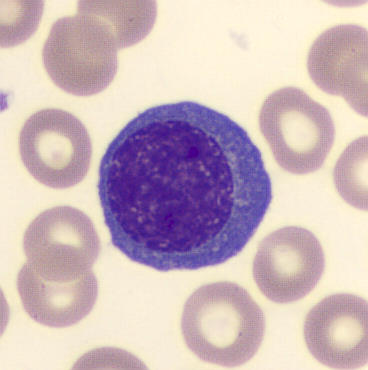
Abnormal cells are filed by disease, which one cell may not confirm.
Microscope photo of a blood film.
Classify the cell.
Hyperbasophilic/activated lymphocyte.